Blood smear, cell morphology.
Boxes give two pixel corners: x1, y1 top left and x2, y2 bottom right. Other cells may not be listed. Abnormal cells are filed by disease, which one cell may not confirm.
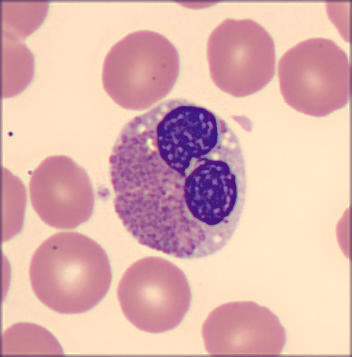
x1=108 y1=97 x2=249 y2=260: eosinophil